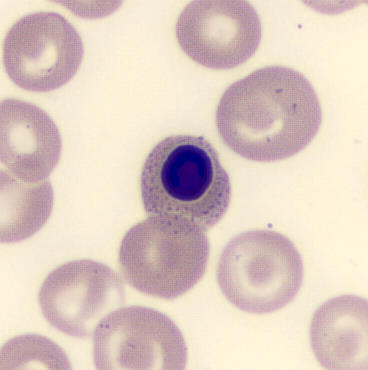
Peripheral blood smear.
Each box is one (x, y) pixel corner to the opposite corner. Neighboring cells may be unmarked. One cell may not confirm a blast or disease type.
(139, 132) to (231, 232): erythroblast